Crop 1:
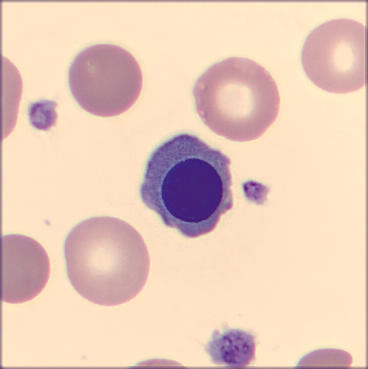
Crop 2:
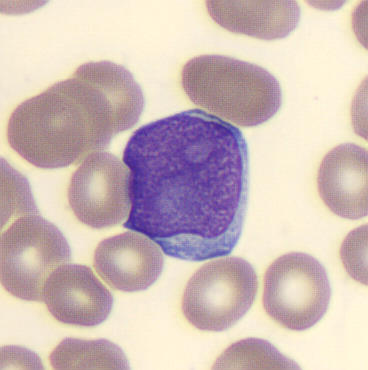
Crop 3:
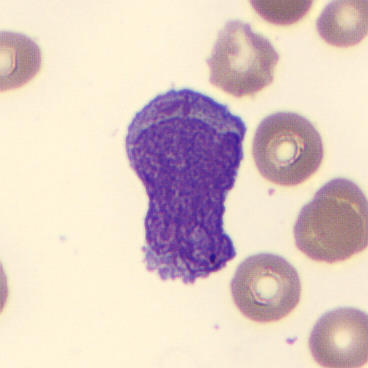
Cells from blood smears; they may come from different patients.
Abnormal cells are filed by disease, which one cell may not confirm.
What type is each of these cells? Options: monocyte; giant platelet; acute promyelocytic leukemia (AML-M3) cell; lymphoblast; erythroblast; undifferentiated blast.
Crop 1: erythroblast
Crop 2: undifferentiated blast
Crop 3: acute promyelocytic leukemia (AML-M3) cell